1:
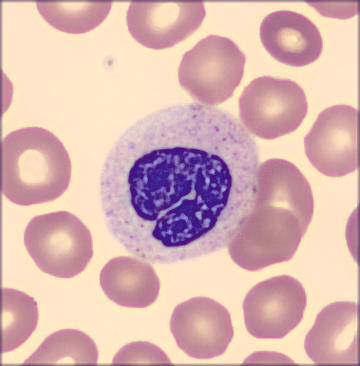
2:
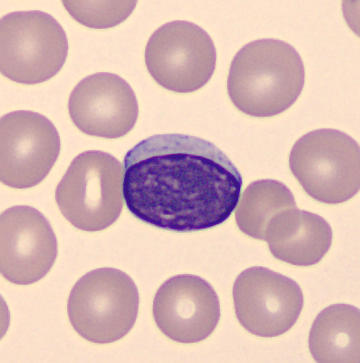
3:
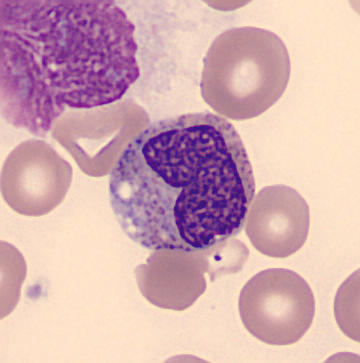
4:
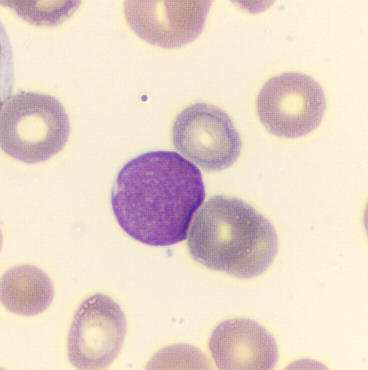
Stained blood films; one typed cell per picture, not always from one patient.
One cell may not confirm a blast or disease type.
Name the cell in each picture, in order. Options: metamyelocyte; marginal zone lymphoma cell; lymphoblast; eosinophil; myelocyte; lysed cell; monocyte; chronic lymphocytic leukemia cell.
1: metamyelocyte
2: chronic lymphocytic leukemia cell
3: metamyelocyte
4: lymphoblast